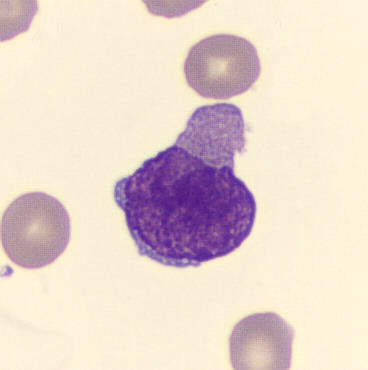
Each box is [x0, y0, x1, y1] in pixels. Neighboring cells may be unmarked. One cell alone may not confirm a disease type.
Blood smear, cell morphology.
Acute promyelocytic leukemia (AML-M3) cell: [113, 103, 259, 271]